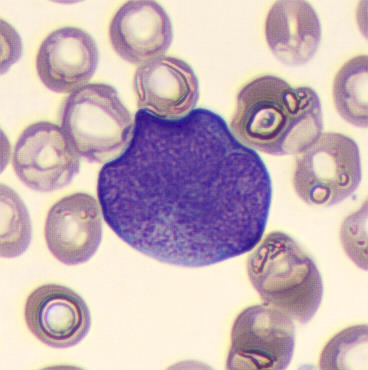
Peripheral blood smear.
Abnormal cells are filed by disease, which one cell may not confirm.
Classified as an acute promyelocytic leukemia (AML-M3) cell.